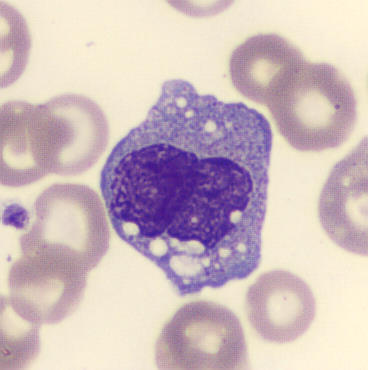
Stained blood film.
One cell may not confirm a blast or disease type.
This is a monocyte.